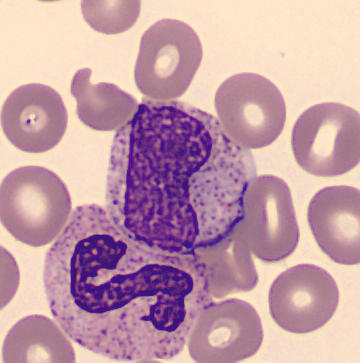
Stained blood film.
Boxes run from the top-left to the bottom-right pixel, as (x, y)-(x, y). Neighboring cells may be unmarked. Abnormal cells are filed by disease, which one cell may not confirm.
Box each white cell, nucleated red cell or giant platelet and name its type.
Neutrophil: (42, 204)-(206, 363)
Metamyelocyte: (104, 97)-(251, 282)